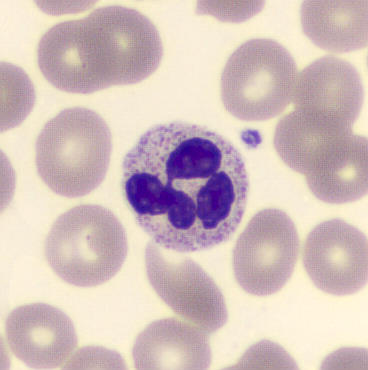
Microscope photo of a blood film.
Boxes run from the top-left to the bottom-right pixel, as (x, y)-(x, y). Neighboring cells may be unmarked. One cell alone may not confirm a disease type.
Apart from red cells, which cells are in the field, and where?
Neutrophil: (121, 118)-(252, 255)